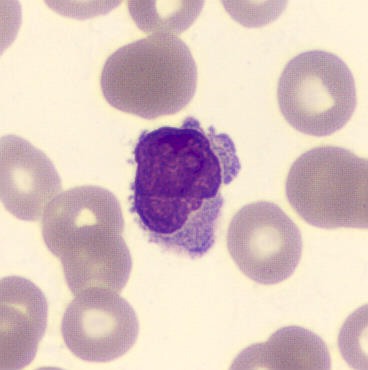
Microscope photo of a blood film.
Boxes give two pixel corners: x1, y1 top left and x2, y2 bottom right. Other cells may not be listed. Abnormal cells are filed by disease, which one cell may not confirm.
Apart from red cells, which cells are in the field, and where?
Sézary cell: x1=128 y1=117 x2=237 y2=260